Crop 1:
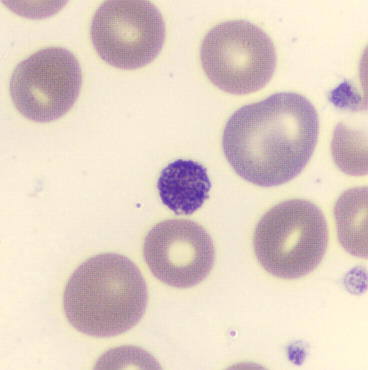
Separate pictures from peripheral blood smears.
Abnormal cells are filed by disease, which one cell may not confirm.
Giant platelet.
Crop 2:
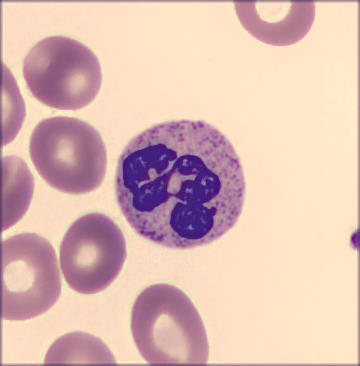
Neutrophil.
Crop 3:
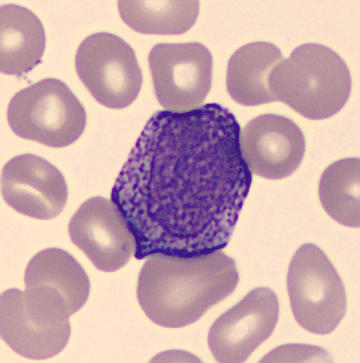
Promyelocyte.
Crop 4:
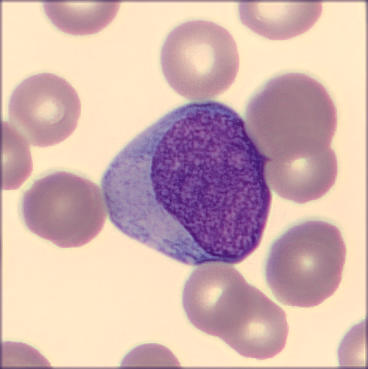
Myeloblast.
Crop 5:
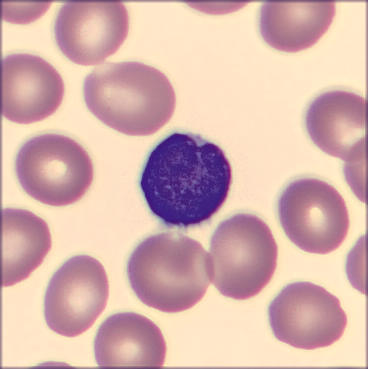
Lymphocyte.
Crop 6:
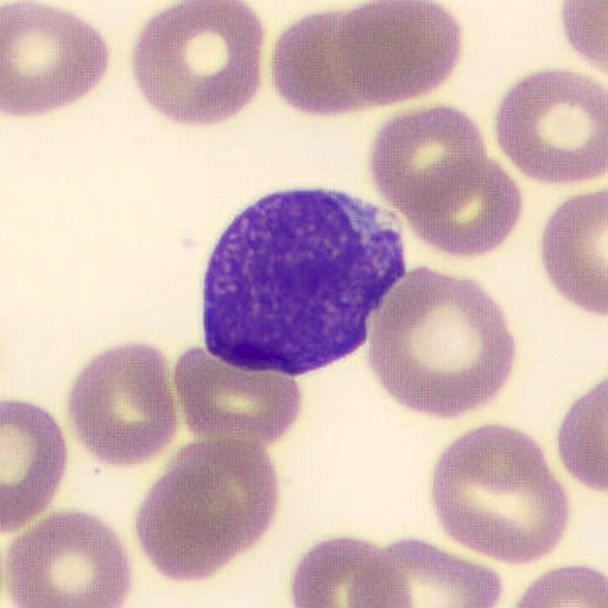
Undifferentiated blast.
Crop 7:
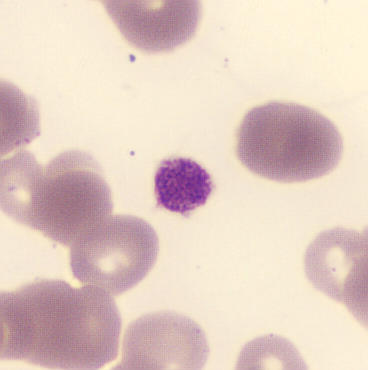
Giant platelet.
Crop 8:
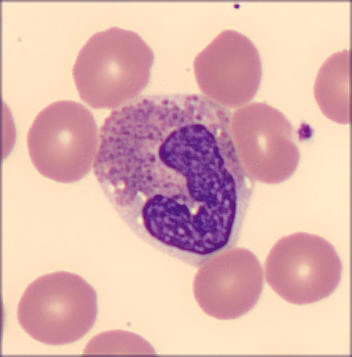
Eosinophil.